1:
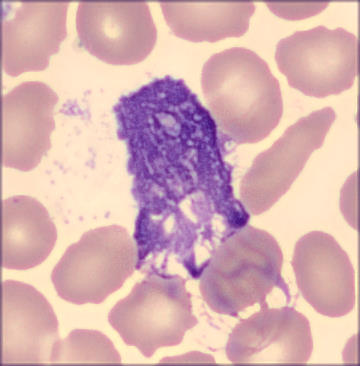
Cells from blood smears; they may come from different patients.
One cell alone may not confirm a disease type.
Lysed cell.
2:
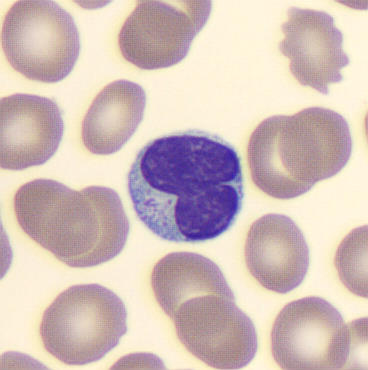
Large granular lymphocyte.
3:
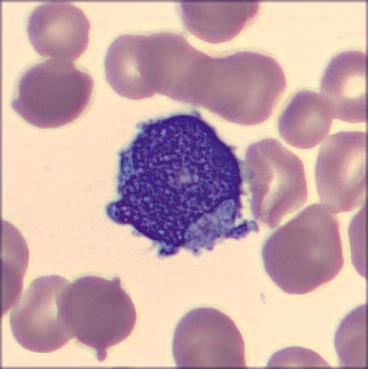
Lymphoblast.
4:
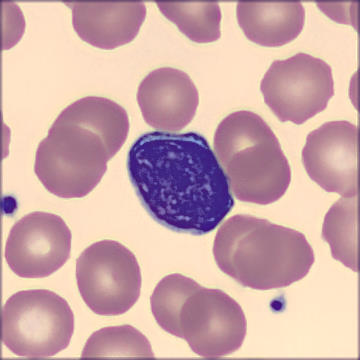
Chronic lymphocytic leukemia cell.